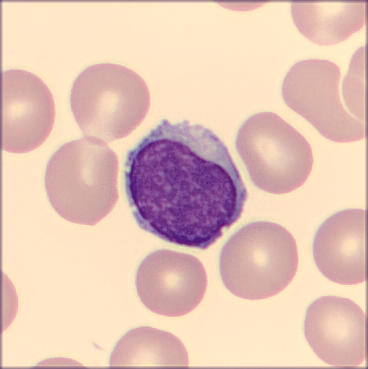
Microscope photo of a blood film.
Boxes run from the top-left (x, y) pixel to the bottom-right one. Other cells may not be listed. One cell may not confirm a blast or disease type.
Lymphocyte: (122, 118) to (246, 248)